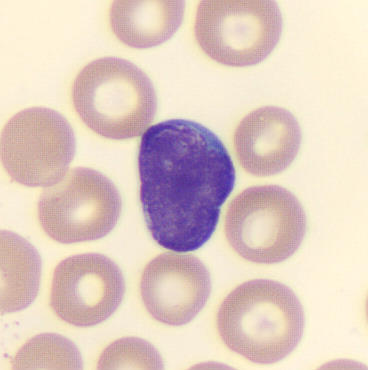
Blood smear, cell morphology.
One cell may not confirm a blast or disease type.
Cell type: lymphoblast.